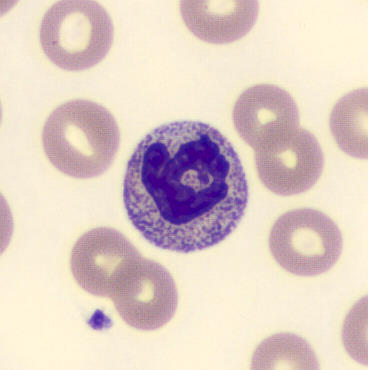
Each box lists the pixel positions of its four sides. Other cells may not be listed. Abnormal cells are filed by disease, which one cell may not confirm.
Blood smear, cell morphology.
Neutrophil: left=121, top=117, right=252, bottom=256